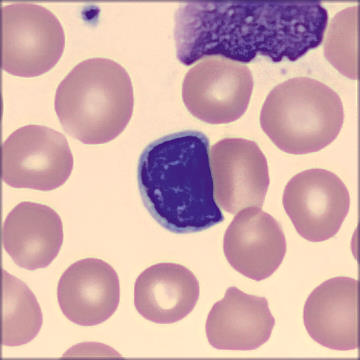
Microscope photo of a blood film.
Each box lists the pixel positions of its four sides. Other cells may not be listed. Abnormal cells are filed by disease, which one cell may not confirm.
Chronic lymphocytic leukemia cell: left=135, top=129, right=222, bottom=234
Lysed cell: left=169, top=0, right=328, bottom=61